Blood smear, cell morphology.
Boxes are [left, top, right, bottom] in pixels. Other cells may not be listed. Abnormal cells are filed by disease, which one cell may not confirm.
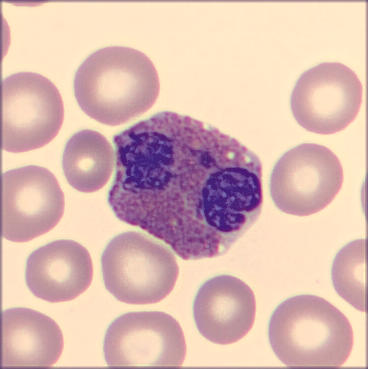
Eosinophil: [106, 107, 264, 259]